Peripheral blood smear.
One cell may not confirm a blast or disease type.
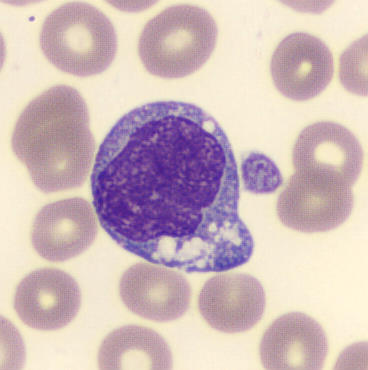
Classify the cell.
The cell is a monocyte.